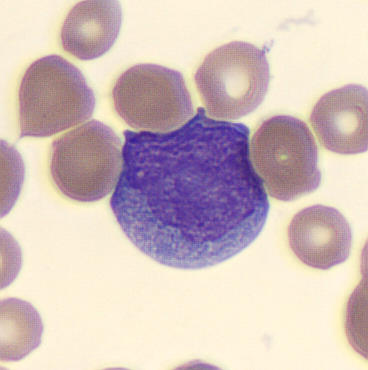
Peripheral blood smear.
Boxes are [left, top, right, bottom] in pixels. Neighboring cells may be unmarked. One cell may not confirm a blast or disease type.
Myeloblast: [108, 109, 271, 271]